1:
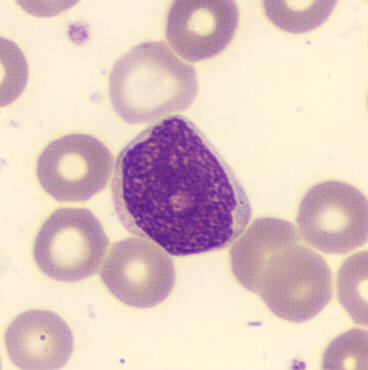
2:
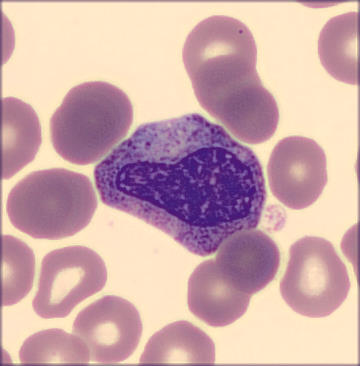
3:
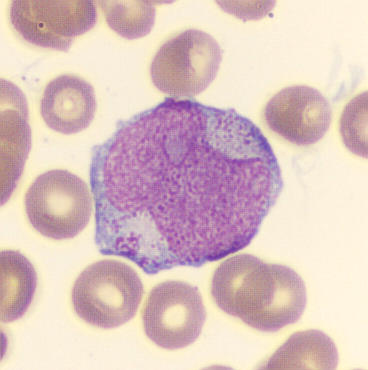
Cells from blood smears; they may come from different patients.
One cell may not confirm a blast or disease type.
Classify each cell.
1: myeloblast
2: metamyelocyte
3: acute promyelocytic leukemia (AML-M3) cell